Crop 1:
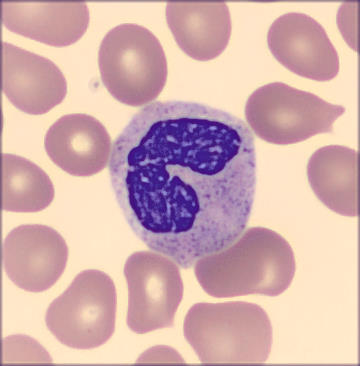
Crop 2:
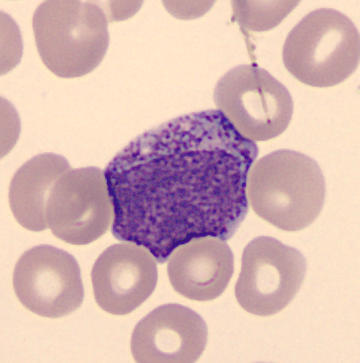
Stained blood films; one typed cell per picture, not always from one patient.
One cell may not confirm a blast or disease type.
Crop 1: neutrophil
Crop 2: promyelocyte